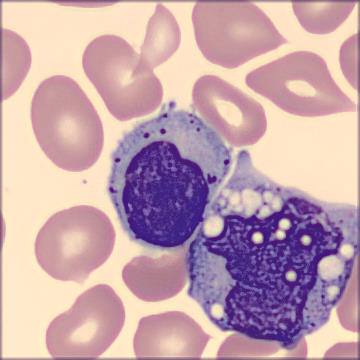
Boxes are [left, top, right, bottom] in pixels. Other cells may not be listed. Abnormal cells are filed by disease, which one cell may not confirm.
Blood smear, cell morphology.
Large granular lymphocyte: [106, 108, 231, 252]
Monocyte: [200, 180, 340, 329]